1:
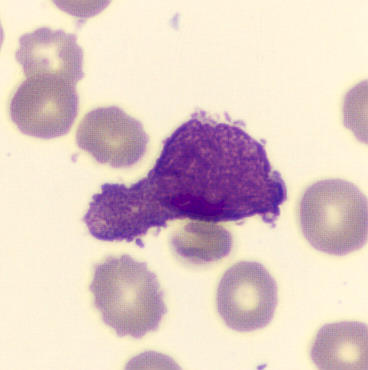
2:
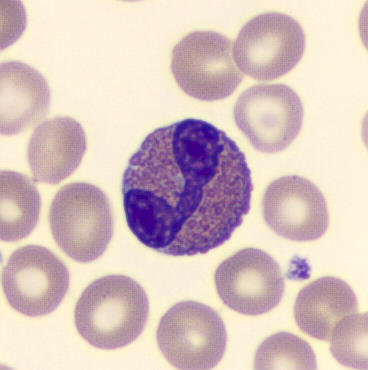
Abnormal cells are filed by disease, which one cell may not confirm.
Stained blood films; one typed cell per picture, not always from one patient.
1: acute promyelocytic leukemia (AML-M3) cell
2: eosinophil